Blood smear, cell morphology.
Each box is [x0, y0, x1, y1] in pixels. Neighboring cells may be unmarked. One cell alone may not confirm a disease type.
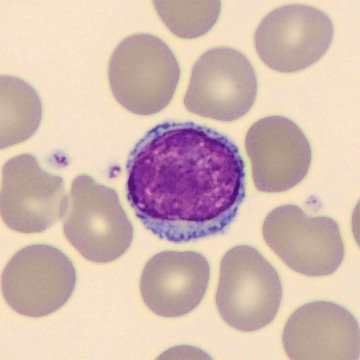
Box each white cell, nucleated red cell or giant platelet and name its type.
Chronic lymphocytic leukemia cell: [124, 117, 249, 245]